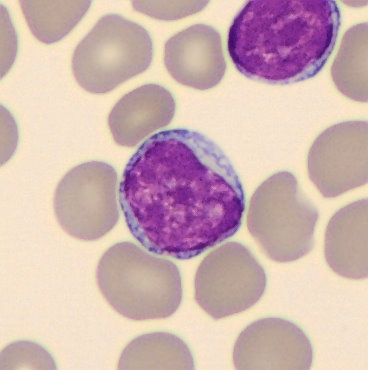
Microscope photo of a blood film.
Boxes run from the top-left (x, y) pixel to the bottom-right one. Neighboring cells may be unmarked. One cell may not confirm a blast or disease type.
Chronic lymphocytic leukemia cell: (115, 124) to (247, 261)
Chronic lymphocytic leukemia cell: (226, 0) to (339, 86)